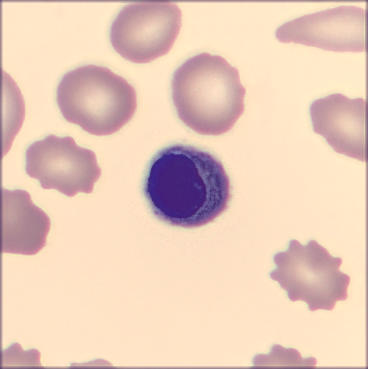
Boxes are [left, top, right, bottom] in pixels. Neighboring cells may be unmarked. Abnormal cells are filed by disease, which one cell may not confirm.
Microscope photo of a blood film.
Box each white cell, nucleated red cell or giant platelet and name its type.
Erythroblast: [140, 140, 232, 229]